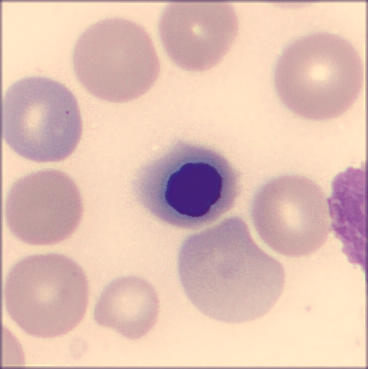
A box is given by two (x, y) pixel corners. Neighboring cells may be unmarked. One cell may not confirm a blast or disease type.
Microscope photo of a blood film.
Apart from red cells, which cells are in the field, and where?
Erythroblast: (135, 141)-(240, 229)